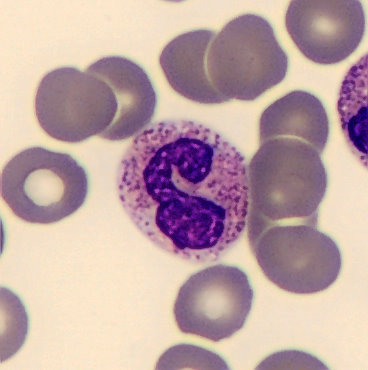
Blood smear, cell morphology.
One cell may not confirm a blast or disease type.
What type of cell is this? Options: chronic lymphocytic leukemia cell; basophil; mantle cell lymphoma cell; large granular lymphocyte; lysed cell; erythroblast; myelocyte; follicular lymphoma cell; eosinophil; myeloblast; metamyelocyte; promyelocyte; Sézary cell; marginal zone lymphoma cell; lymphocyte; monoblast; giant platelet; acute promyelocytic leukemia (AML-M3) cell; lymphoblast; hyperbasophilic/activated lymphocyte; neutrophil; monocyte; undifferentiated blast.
Neutrophil.